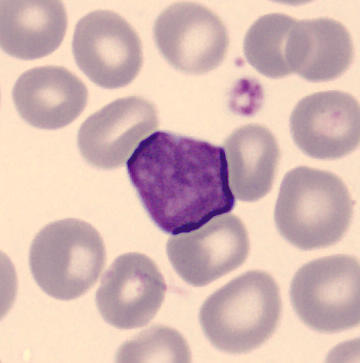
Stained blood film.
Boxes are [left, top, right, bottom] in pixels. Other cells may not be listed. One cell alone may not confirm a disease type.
[125, 128, 237, 235]: follicular lymphoma cell